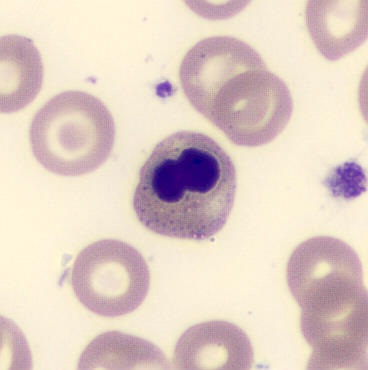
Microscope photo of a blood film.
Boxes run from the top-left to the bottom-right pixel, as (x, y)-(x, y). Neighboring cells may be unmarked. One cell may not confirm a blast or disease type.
Erythroblast: (131, 127)-(239, 242)